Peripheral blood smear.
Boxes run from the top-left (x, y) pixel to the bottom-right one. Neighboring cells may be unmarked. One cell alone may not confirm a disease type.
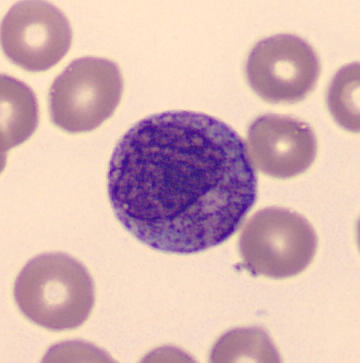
Promyelocyte: (105, 106) to (258, 253)